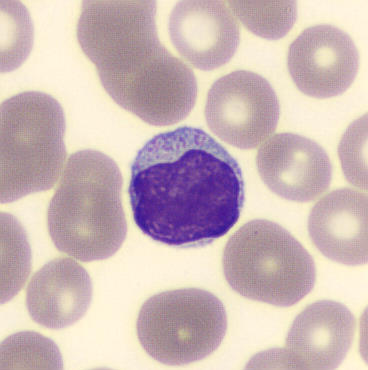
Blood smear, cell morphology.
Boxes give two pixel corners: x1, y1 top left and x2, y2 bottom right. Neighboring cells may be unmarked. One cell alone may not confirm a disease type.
x1=127 y1=124 x2=246 y2=250: large granular lymphocyte